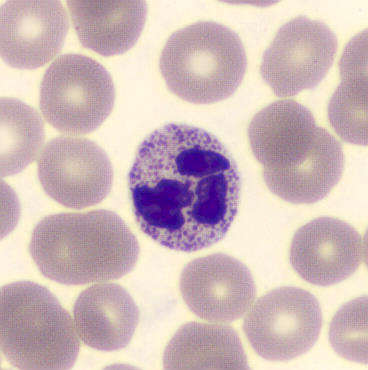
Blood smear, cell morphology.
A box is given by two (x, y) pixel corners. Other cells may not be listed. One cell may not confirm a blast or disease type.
(127, 119)-(243, 253): neutrophil